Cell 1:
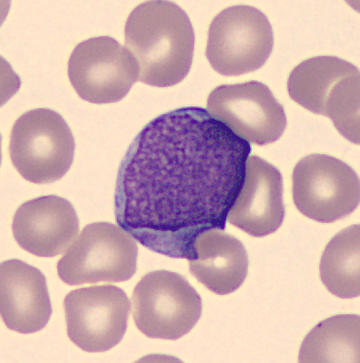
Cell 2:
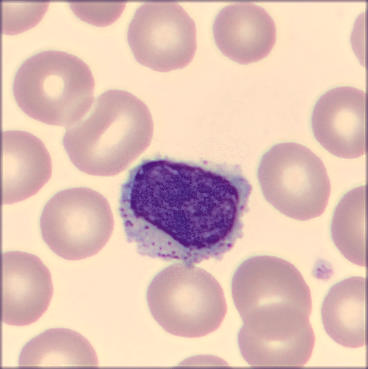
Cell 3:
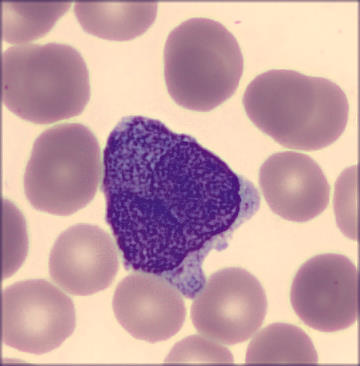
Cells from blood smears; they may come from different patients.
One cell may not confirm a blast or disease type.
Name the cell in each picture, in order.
Cell 1: undifferentiated blast
Cell 2: large granular lymphocyte
Cell 3: acute promyelocytic leukemia (AML-M3) cell